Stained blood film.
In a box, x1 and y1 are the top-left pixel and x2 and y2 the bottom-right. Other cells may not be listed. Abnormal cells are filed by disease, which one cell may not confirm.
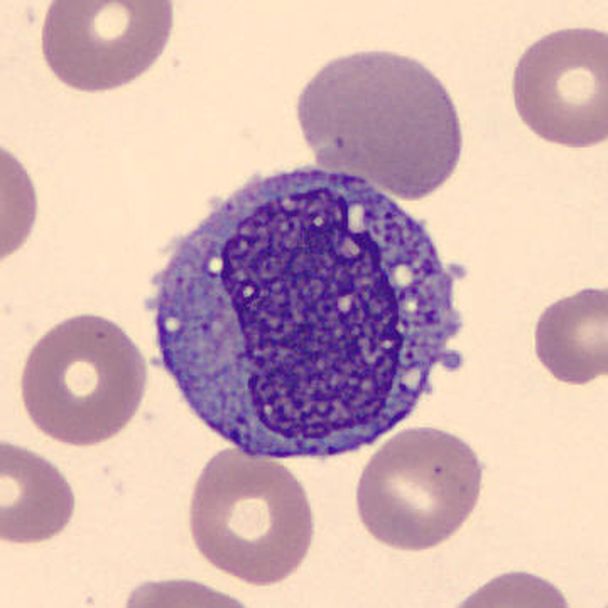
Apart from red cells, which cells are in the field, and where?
Monoblast: x1=147 y1=160 x2=465 y2=460